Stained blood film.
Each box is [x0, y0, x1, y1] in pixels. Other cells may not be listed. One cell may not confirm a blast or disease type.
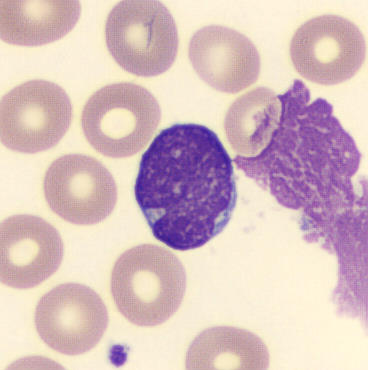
[132, 119, 240, 254]: mantle cell lymphoma cell
[255, 72, 364, 301]: lysed cell